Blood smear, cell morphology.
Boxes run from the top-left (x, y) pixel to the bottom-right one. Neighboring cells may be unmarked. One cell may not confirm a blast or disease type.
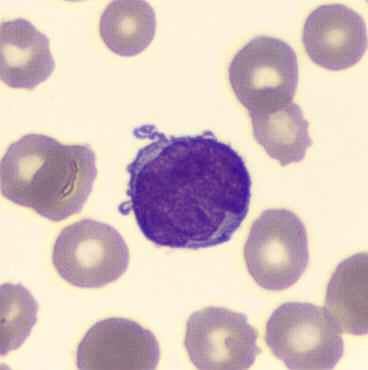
Acute promyelocytic leukemia (AML-M3) cell: (123, 126) to (254, 253)